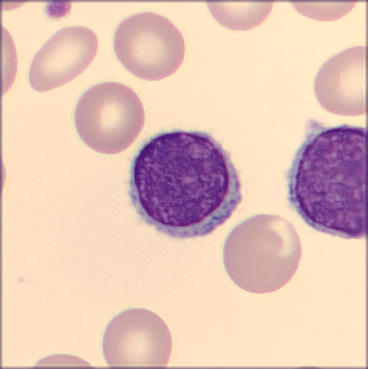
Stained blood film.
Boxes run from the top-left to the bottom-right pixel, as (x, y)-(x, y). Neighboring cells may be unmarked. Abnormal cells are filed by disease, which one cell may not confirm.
Marginal zone lymphoma cell: (128, 127)-(242, 240)
Lysed cell: (274, 131)-(368, 242)